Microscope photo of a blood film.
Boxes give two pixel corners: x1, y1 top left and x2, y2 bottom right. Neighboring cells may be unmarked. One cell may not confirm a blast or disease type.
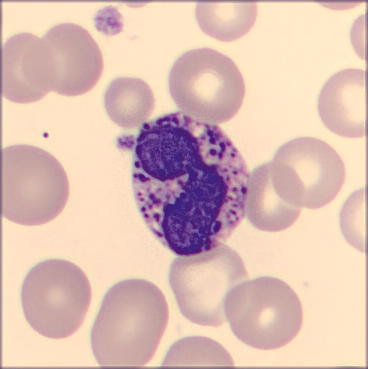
Basophil: x1=128 y1=108 x2=248 y2=258